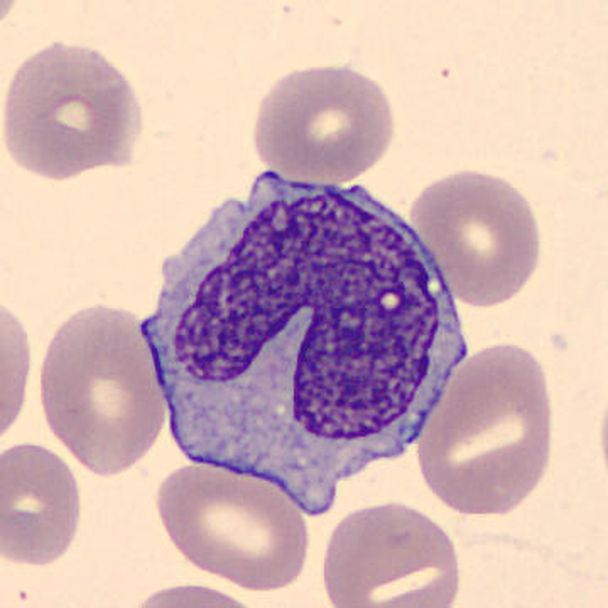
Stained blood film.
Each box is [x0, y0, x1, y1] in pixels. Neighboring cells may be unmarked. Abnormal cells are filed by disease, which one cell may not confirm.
[142, 167, 461, 515]: monocyte